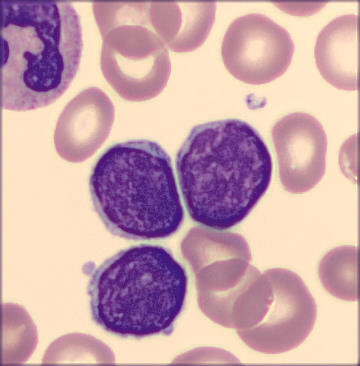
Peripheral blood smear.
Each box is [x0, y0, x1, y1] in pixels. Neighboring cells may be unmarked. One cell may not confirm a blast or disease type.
[85, 243, 188, 338]: chronic lymphocytic leukemia cell
[87, 137, 183, 240]: chronic lymphocytic leukemia cell
[175, 118, 270, 228]: chronic lymphocytic leukemia cell
3 cells are marked: chronic lymphocytic leukemia cell (3).